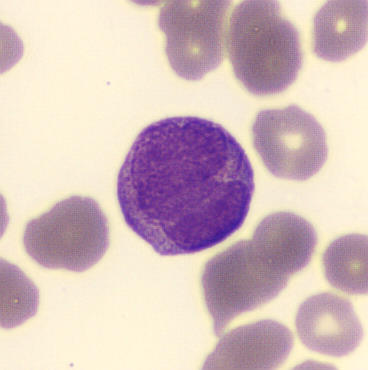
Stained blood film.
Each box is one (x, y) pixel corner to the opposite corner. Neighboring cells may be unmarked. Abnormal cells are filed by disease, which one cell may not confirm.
(114, 113) to (257, 259): acute promyelocytic leukemia (AML-M3) cell